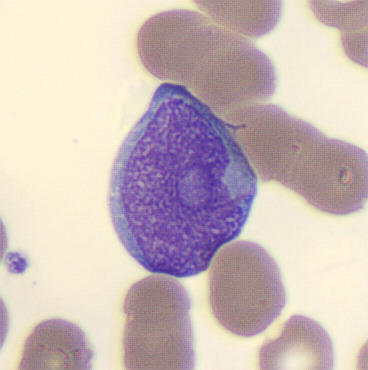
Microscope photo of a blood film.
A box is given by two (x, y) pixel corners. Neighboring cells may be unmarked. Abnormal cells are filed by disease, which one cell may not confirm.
(103, 77)-(260, 282): myeloblast